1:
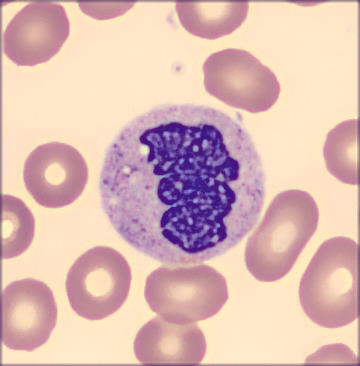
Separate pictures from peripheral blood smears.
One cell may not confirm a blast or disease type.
Neutrophil.
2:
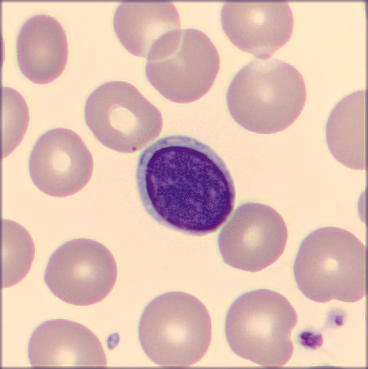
Chronic lymphocytic leukemia cell.
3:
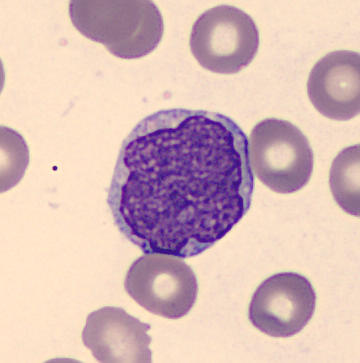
Mantle cell lymphoma cell.